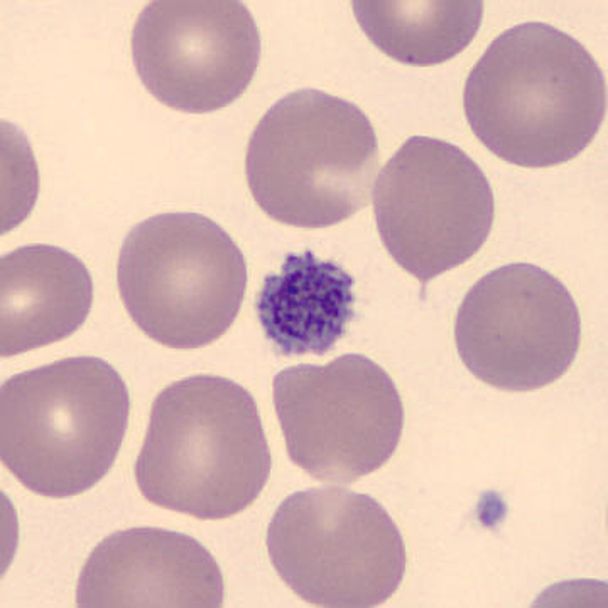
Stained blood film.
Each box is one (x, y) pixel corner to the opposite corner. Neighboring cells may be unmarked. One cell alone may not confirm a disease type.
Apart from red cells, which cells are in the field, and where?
Giant platelet: (254, 237) to (346, 357)